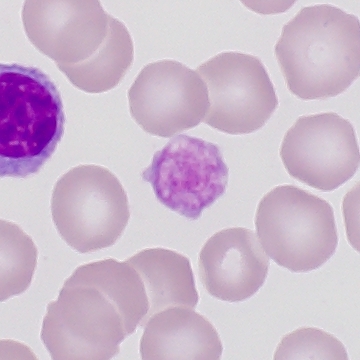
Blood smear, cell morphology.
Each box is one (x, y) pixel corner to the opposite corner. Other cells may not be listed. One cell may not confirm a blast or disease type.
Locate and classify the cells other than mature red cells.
Lymphocyte: (0, 69) to (73, 168)
Giant platelet: (142, 134) to (231, 218)